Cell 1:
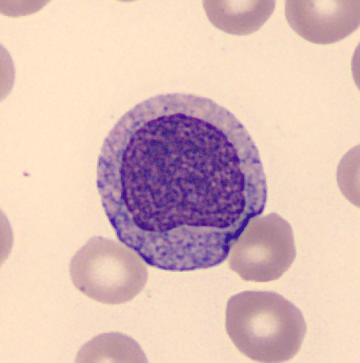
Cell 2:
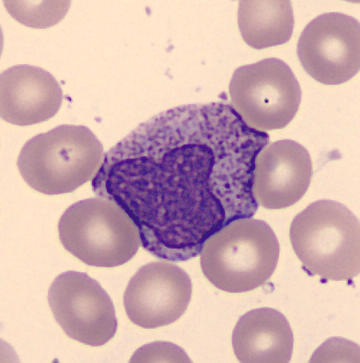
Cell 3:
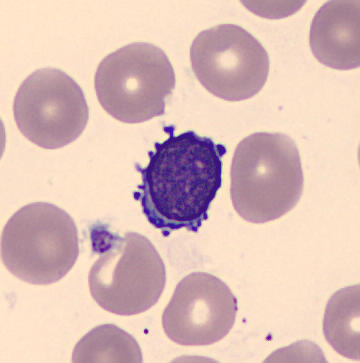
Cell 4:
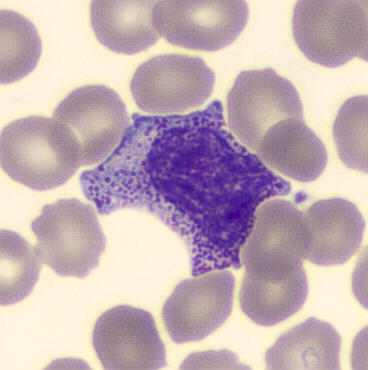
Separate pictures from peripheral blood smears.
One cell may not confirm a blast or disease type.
Cell 1: monocyte
Cell 2: metamyelocyte
Cell 3: chronic lymphocytic leukemia cell
Cell 4: myelocyte